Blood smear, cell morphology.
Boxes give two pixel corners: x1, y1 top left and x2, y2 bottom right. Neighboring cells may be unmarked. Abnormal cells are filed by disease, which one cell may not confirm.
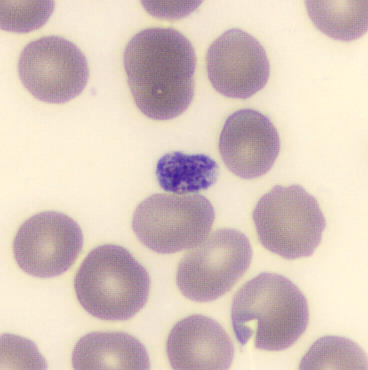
x1=153 y1=148 x2=220 y2=194: giant platelet